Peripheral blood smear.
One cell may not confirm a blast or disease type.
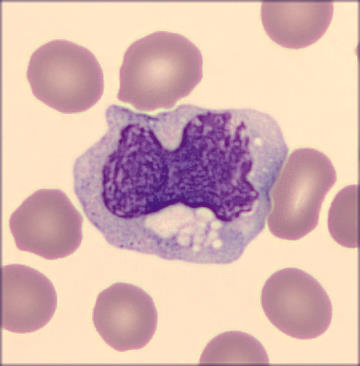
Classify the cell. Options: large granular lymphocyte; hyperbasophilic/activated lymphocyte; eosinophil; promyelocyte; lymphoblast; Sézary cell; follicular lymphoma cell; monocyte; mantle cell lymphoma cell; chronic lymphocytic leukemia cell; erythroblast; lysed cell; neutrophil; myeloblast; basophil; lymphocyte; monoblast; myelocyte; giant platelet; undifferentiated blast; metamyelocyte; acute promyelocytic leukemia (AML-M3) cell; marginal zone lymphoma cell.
Monocyte.